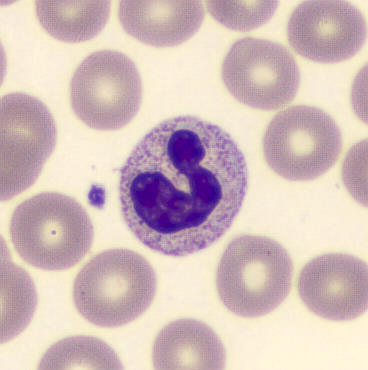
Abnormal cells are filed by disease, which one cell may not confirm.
Stained blood film.
Neutrophil.